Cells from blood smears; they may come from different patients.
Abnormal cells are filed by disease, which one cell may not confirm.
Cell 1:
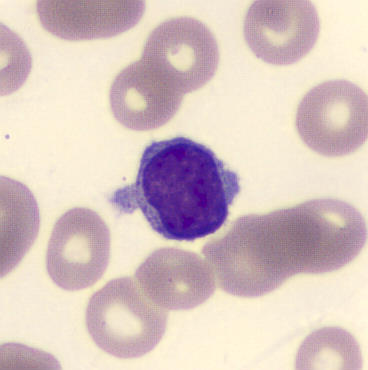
Lymphocyte.
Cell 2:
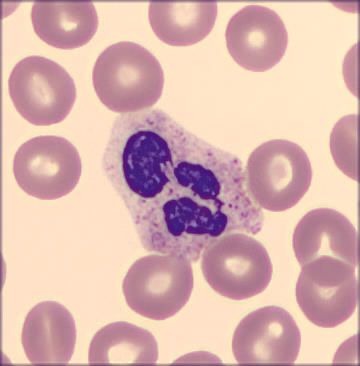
Neutrophil.
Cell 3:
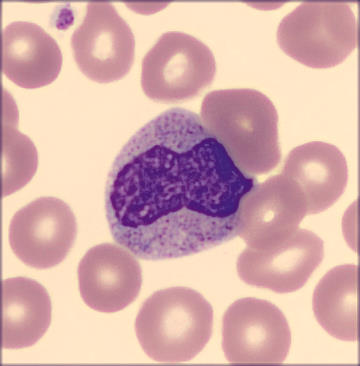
Metamyelocyte.
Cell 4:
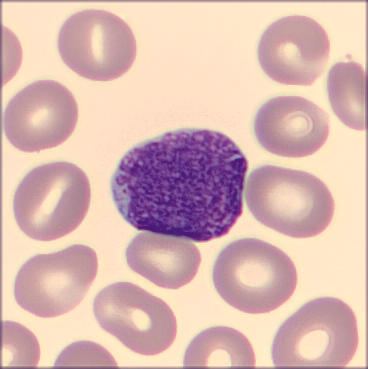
Lymphoblast.